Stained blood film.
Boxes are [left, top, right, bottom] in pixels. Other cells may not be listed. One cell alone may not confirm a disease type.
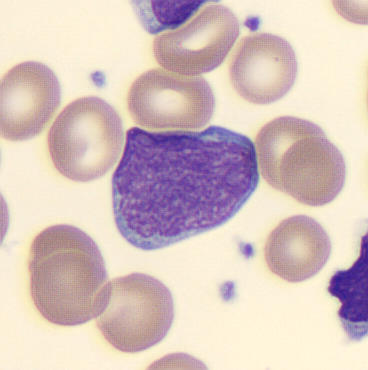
Lymphoblast: [107, 122, 262, 252]